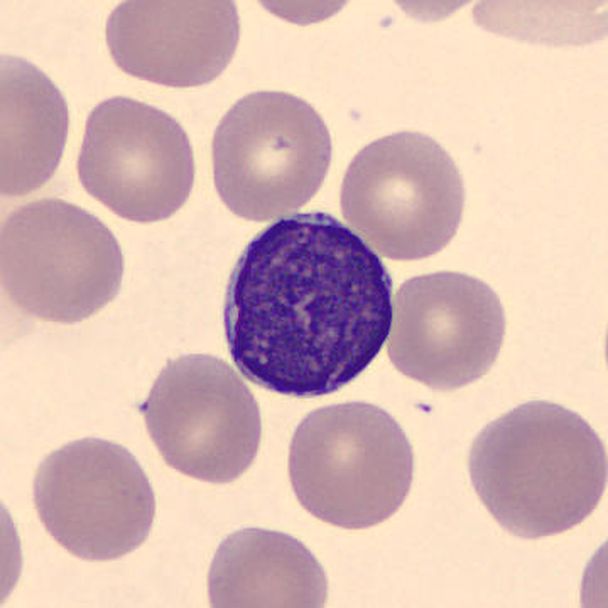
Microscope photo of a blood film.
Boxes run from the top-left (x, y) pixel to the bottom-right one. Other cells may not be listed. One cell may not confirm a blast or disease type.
Lymphocyte: (221, 206) to (395, 398)